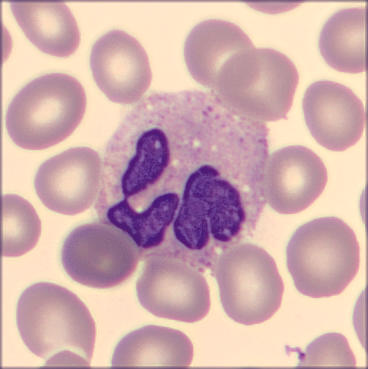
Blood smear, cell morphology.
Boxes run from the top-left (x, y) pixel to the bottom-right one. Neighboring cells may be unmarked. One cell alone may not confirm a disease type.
(94, 85) to (271, 275): neutrophil